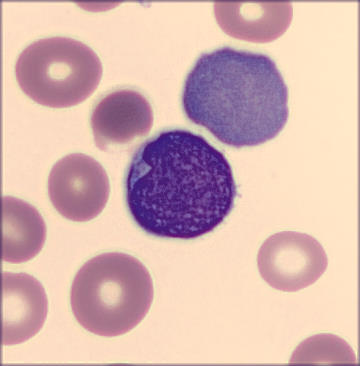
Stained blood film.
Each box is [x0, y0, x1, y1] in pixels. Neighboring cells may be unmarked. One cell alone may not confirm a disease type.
Lymphoblast: [123, 128, 237, 240]